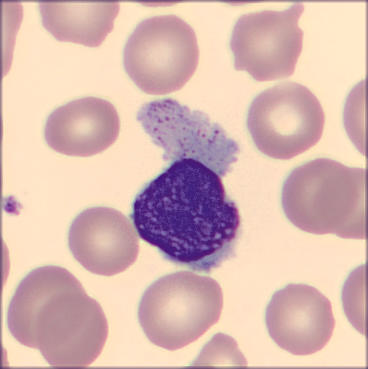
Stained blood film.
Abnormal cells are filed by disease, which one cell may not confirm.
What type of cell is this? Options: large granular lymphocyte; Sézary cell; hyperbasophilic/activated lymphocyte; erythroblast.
This is a large granular lymphocyte.